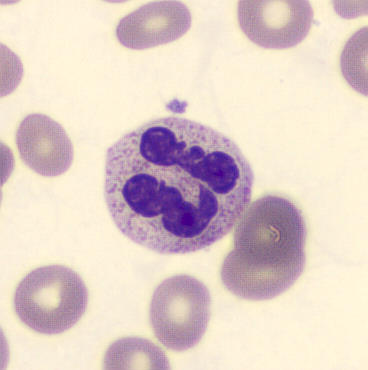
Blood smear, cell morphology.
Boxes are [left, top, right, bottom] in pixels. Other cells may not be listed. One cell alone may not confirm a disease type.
Neutrophil: [99, 114, 254, 259]